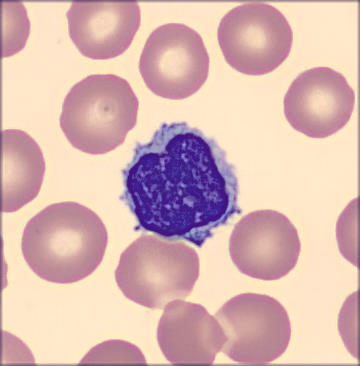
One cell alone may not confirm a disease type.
Blood smear, cell morphology.
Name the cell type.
The cell is a follicular lymphoma cell.